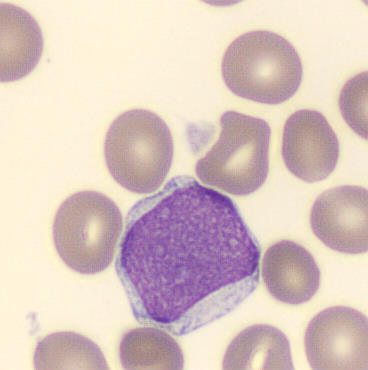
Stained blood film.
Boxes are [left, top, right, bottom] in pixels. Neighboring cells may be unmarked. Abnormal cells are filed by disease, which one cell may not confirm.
[114, 176, 263, 336]: undifferentiated blast